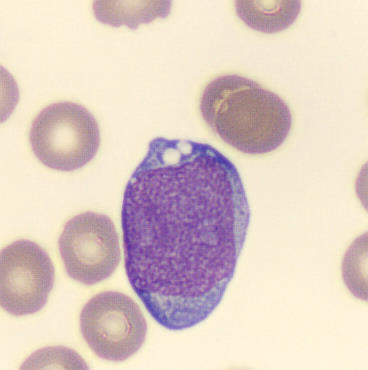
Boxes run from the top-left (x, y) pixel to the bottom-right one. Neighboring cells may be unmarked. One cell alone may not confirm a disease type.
Stained blood film.
Undifferentiated blast: (115, 133) to (254, 334)